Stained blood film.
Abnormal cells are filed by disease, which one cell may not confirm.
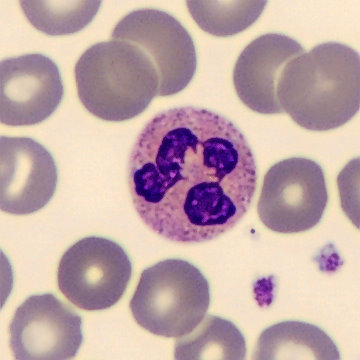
Cell type: neutrophil.